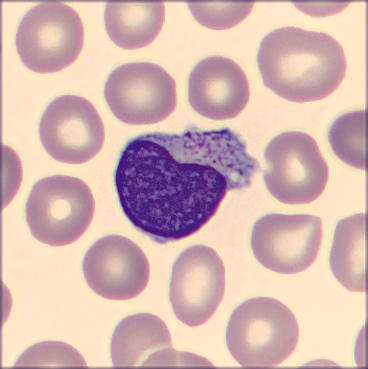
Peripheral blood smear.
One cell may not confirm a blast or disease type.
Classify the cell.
This is a large granular lymphocyte.